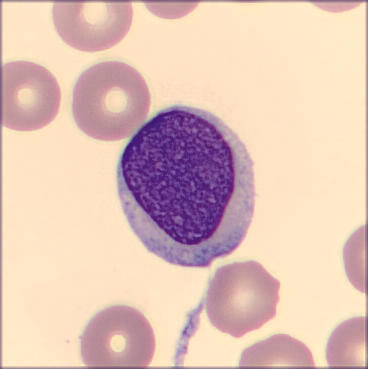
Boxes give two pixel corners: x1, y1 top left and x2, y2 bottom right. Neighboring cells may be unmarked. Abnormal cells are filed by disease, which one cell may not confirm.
Peripheral blood smear.
Myeloblast: x1=114 y1=105 x2=257 y2=268